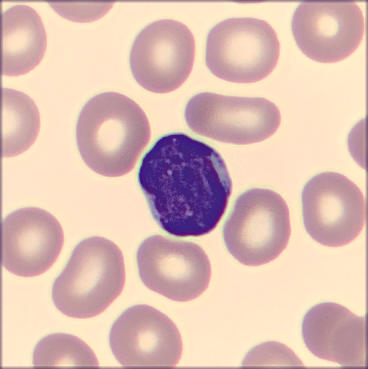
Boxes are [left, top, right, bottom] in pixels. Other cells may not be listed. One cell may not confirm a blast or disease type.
Stained blood film.
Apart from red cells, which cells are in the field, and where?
Chronic lymphocytic leukemia cell: [136, 131, 232, 237]